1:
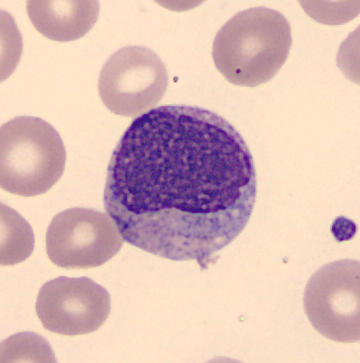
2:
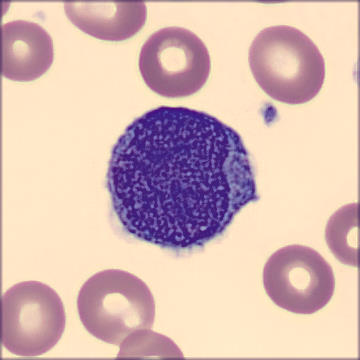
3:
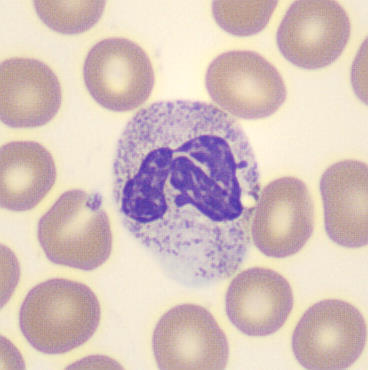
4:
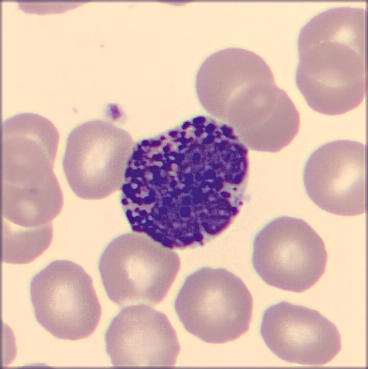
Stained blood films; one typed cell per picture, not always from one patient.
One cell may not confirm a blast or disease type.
1: myelocyte
2: acute promyelocytic leukemia (AML-M3) cell
3: neutrophil
4: basophil